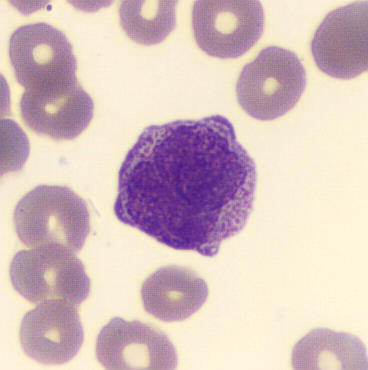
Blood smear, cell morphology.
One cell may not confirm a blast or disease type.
The cell is an acute promyelocytic leukemia (AML-M3) cell.